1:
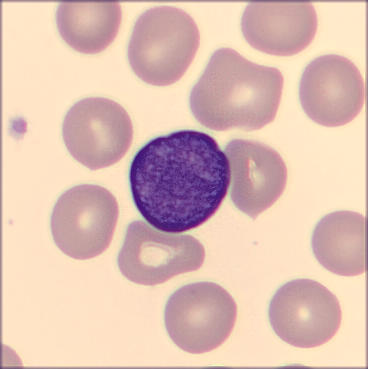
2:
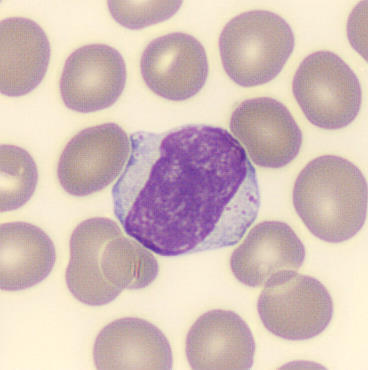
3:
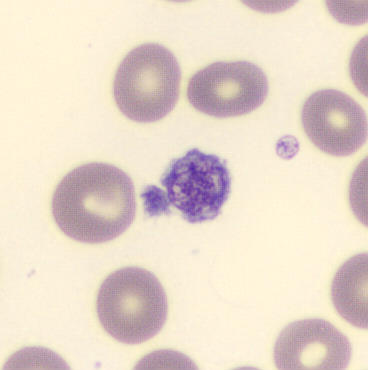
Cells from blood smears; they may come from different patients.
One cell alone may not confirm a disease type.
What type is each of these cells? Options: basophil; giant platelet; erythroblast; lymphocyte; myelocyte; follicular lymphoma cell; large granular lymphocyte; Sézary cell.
1: follicular lymphoma cell
2: large granular lymphocyte
3: giant platelet